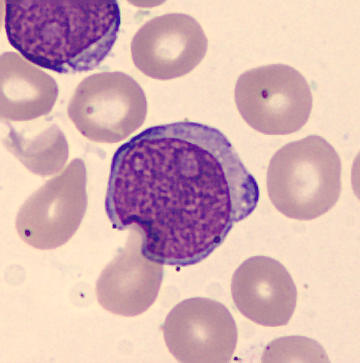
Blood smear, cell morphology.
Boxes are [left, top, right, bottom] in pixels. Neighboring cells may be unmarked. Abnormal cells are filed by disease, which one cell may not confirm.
[102, 118, 256, 268]: myeloblast